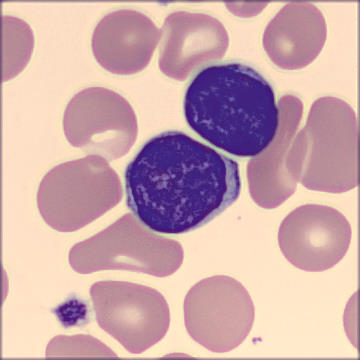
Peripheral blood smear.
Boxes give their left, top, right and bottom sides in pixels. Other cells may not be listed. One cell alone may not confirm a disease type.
left=124, top=130, right=239, bottom=235: chronic lymphocytic leukemia cell
left=183, top=60, right=277, bottom=155: chronic lymphocytic leukemia cell